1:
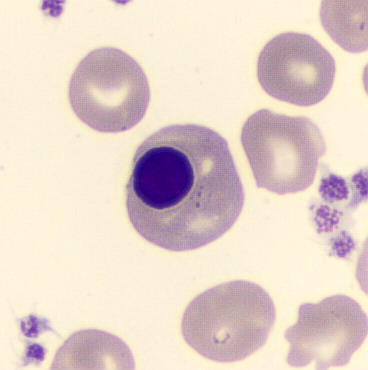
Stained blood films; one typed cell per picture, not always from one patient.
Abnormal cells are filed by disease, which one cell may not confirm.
Erythroblast.
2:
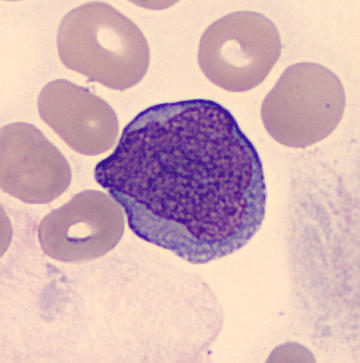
Myeloblast.